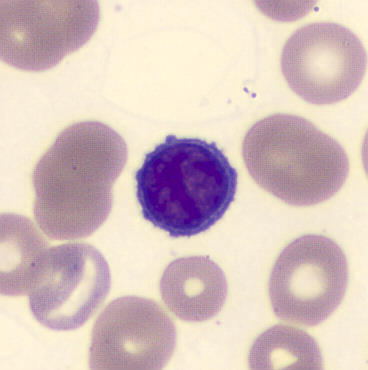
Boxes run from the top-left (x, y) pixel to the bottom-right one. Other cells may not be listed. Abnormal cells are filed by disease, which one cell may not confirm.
Blood smear, cell morphology.
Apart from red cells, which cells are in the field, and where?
Lymphocyte: (133, 132) to (240, 241)